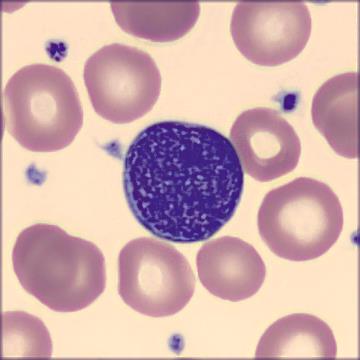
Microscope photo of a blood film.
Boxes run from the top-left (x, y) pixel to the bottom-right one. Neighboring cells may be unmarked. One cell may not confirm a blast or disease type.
Undifferentiated blast: (122, 117) to (245, 245)